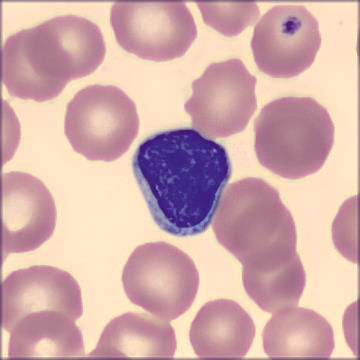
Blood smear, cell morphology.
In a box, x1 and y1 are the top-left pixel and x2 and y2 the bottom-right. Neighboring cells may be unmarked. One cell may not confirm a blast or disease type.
x1=131 y1=124 x2=232 y2=236: chronic lymphocytic leukemia cell